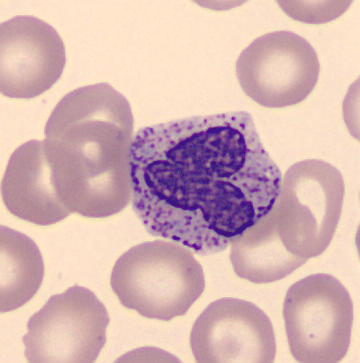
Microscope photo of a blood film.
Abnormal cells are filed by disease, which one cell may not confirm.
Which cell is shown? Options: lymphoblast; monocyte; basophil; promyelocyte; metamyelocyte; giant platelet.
Metamyelocyte.